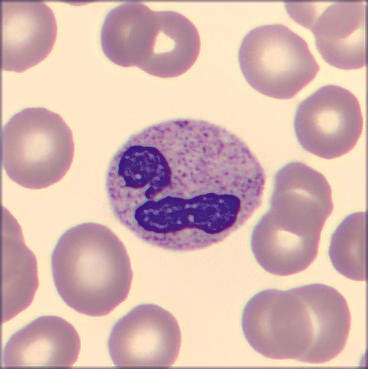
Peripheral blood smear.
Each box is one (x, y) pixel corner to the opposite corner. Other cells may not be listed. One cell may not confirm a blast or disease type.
Neutrophil: (103, 116) to (266, 255)